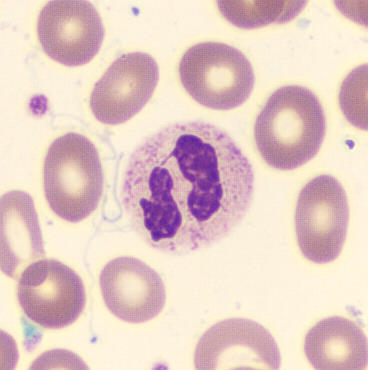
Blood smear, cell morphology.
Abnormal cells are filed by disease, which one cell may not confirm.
Neutrophil.